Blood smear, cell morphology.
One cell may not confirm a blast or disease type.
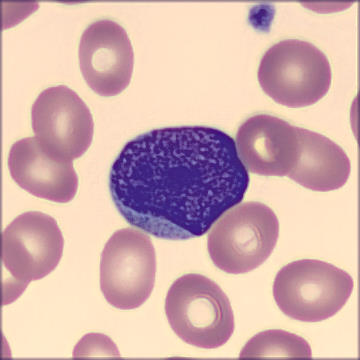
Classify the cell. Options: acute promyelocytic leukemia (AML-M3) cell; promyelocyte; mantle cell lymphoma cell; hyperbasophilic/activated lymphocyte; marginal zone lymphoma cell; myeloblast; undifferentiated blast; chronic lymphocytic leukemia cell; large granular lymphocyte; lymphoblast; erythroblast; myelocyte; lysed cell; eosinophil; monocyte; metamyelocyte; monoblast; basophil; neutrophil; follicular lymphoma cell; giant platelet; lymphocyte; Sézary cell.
The cell is an undifferentiated blast.